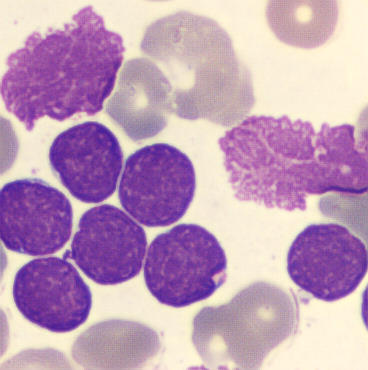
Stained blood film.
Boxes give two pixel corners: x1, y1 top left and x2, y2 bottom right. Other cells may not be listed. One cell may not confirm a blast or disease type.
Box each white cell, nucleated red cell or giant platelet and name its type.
9 cells are marked: follicular lymphoma cell (7), monocyte (1) and lysed cell (1).
Monocyte: x1=0 y1=10 x2=123 y2=106
Follicular lymphoma cell: x1=1 y1=176 x2=74 y2=257
Follicular lymphoma cell: x1=13 y1=265 x2=71 y2=335
Follicular lymphoma cell: x1=52 y1=123 x2=105 y2=186
Follicular lymphoma cell: x1=64 y1=188 x2=134 y2=277
Follicular lymphoma cell: x1=118 y1=142 x2=198 y2=225
Follicular lymphoma cell: x1=143 y1=222 x2=228 y2=307
Lysed cell: x1=226 y1=84 x2=368 y2=204
Follicular lymphoma cell: x1=284 y1=214 x2=367 y2=305